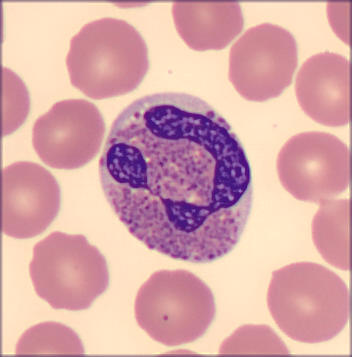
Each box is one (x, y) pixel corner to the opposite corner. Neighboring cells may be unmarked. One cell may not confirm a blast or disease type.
Blood smear, cell morphology.
Eosinophil: (98, 89) to (255, 264)